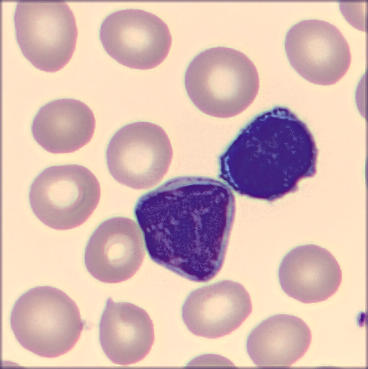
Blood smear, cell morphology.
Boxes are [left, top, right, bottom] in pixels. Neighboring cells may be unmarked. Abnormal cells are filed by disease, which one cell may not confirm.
Chronic lymphocytic leukemia cell: [132, 173, 236, 282]
Chronic lymphocytic leukemia cell: [217, 104, 317, 202]